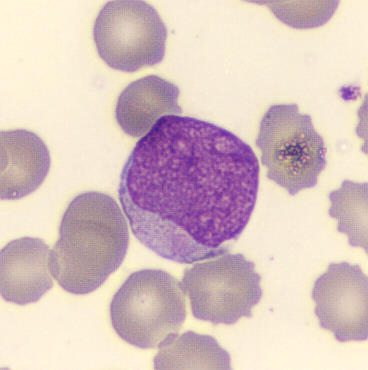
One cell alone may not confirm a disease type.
Blood smear, cell morphology.
This is a monoblast.